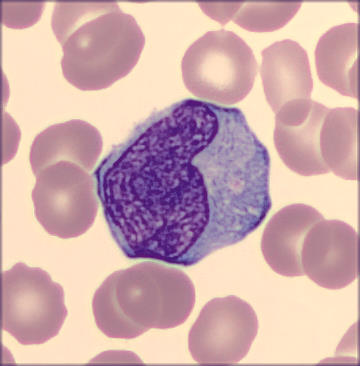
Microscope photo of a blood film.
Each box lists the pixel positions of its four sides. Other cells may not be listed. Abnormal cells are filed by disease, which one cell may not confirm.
Hyperbasophilic/activated lymphocyte: left=93, top=97, right=273, bottom=268